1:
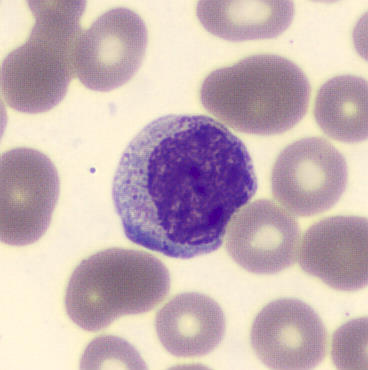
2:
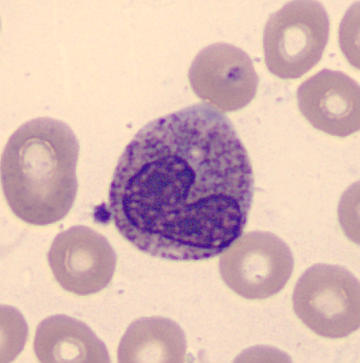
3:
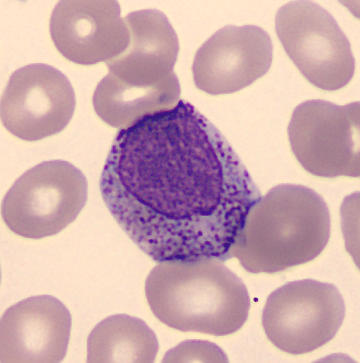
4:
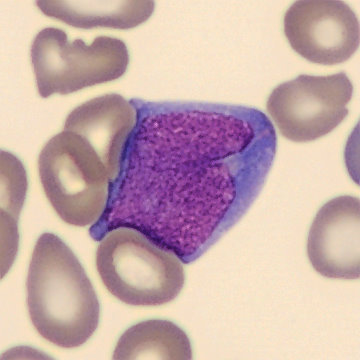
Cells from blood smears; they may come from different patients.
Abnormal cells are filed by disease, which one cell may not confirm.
1: myelocyte
2: metamyelocyte
3: promyelocyte
4: undifferentiated blast